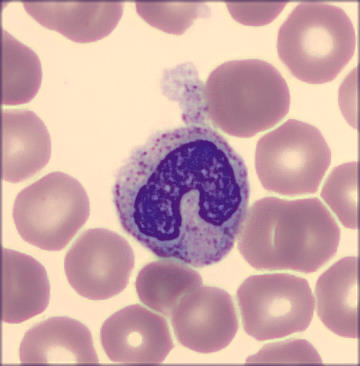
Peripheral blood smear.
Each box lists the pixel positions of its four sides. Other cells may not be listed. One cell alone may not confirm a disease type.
Neutrophil: left=112, top=123, right=251, bottom=268